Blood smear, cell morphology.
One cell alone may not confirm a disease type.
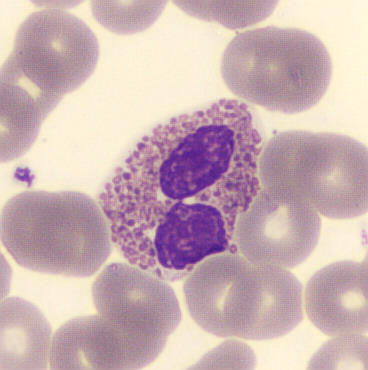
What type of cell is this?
Eosinophil.